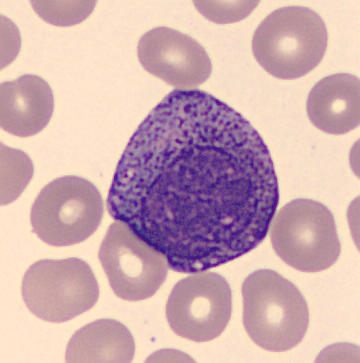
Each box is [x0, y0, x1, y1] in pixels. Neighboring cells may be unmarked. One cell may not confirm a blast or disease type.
Microscope photo of a blood film.
[105, 86, 280, 274]: promyelocyte